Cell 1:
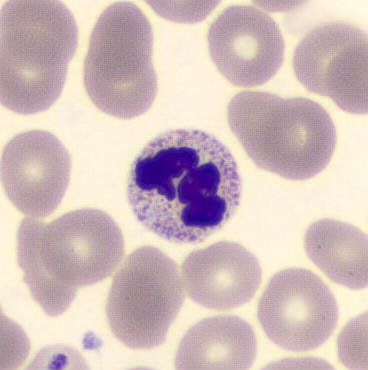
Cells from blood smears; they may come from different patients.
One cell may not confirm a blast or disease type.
Neutrophil.
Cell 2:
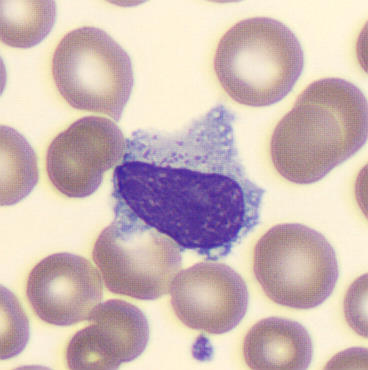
Large granular lymphocyte.
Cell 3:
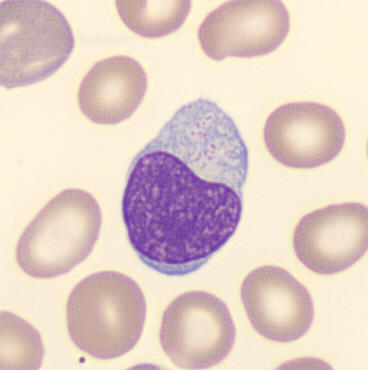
Hyperbasophilic/activated lymphocyte.
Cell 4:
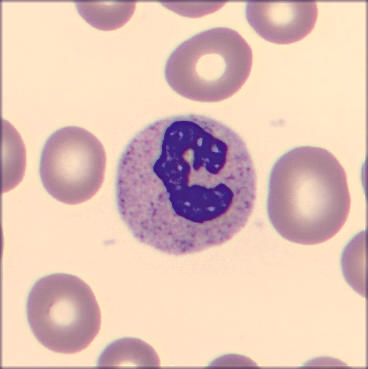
Neutrophil.
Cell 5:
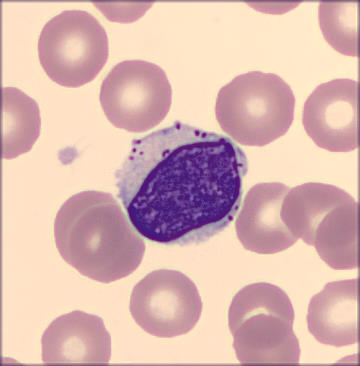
Large granular lymphocyte.
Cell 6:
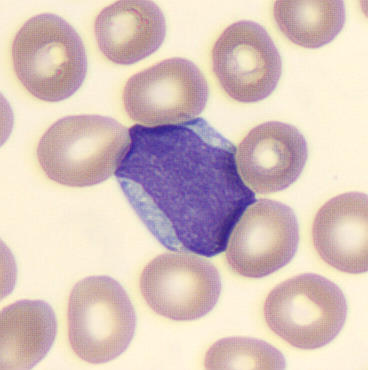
Undifferentiated blast.